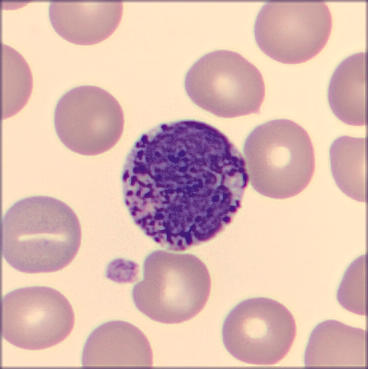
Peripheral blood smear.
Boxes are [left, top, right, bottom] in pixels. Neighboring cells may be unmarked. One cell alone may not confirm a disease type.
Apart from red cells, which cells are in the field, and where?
Basophil: [121, 116, 246, 252]